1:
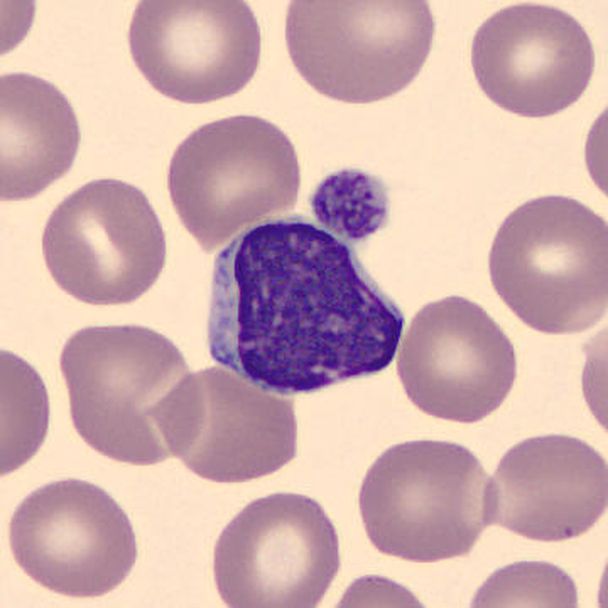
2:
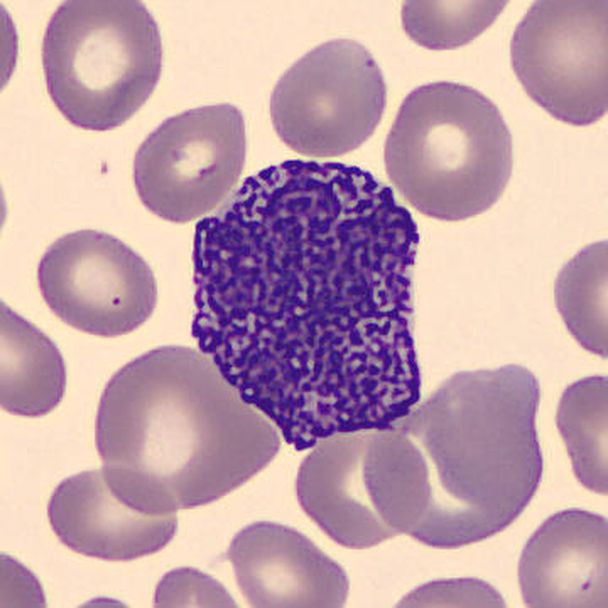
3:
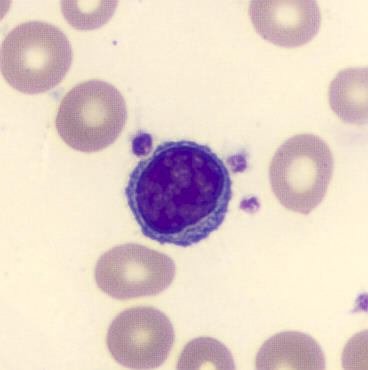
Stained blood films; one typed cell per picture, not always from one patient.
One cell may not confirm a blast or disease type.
1: chronic lymphocytic leukemia cell
2: basophil
3: lymphocyte